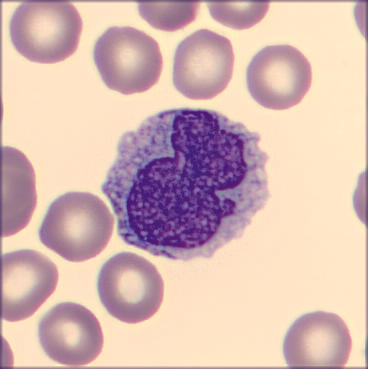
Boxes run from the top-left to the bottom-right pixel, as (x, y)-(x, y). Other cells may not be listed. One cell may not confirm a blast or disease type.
Peripheral blood smear.
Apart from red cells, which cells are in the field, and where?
Monocyte: (100, 104)-(270, 261)